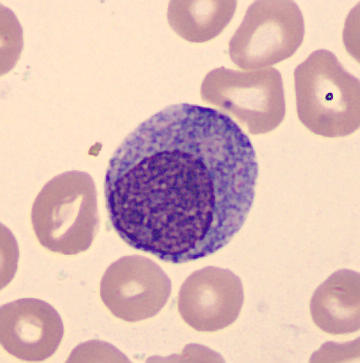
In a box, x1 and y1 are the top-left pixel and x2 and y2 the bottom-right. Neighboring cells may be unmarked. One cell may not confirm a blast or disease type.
Stained blood film.
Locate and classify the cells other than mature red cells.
Hyperbasophilic/activated lymphocyte: x1=101 y1=101 x2=259 y2=265